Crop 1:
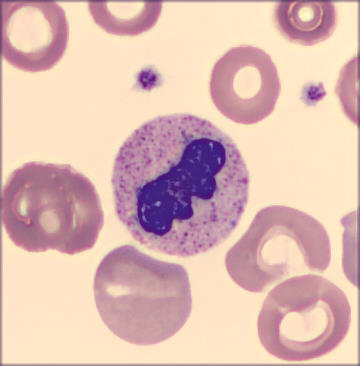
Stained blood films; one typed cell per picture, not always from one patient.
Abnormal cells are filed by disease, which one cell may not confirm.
Neutrophil.
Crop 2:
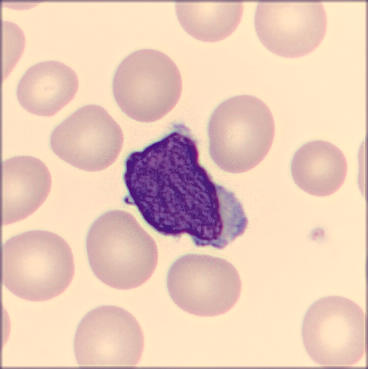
Sézary cell.